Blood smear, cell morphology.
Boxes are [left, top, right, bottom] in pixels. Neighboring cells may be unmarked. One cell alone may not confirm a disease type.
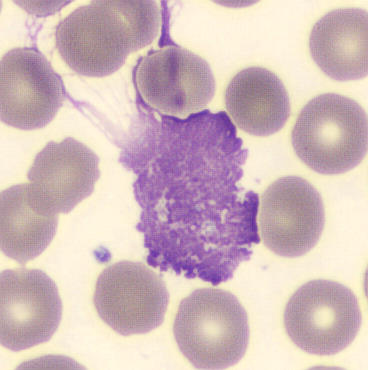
[123, 108, 263, 284]: lysed cell